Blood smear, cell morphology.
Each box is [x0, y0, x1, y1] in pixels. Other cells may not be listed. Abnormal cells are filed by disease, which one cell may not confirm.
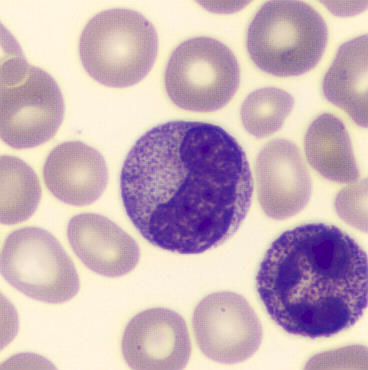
[115, 117, 258, 260]: metamyelocyte